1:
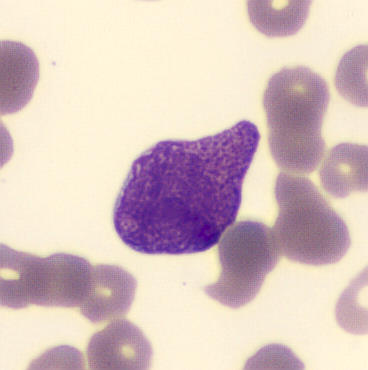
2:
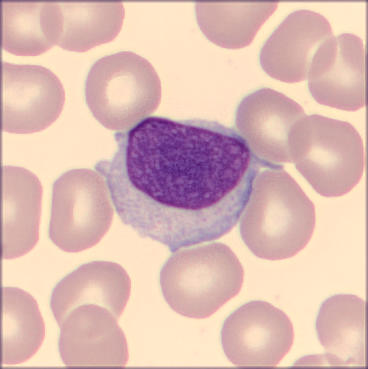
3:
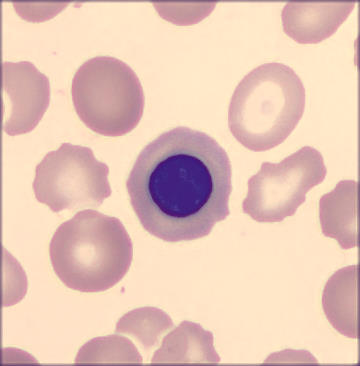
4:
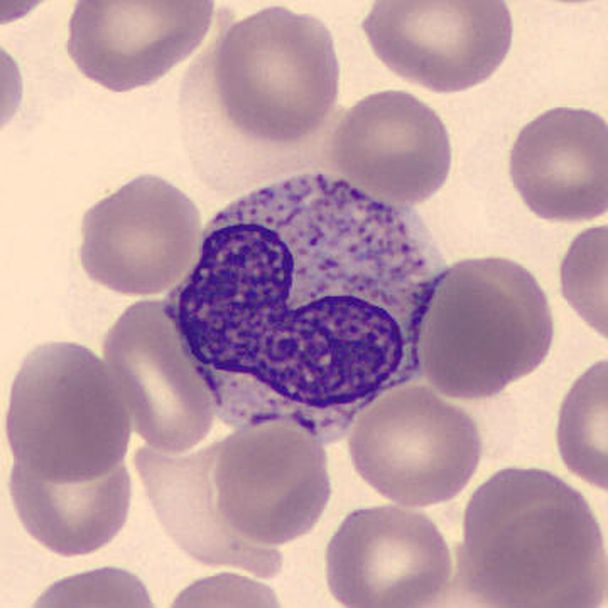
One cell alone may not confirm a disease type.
Stained blood films; one typed cell per picture, not always from one patient.
1: acute promyelocytic leukemia (AML-M3) cell
2: hyperbasophilic/activated lymphocyte
3: erythroblast
4: metamyelocyte